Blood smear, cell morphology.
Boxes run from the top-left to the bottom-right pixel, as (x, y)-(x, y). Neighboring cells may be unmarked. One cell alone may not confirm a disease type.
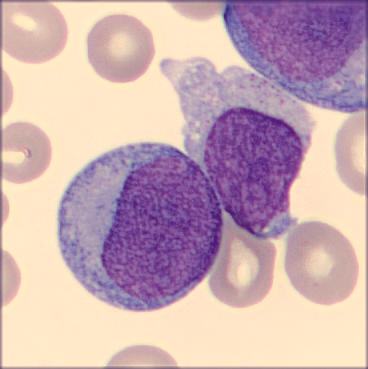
(54, 138)-(223, 316): monoblast
(158, 65)-(337, 251): lymphocyte